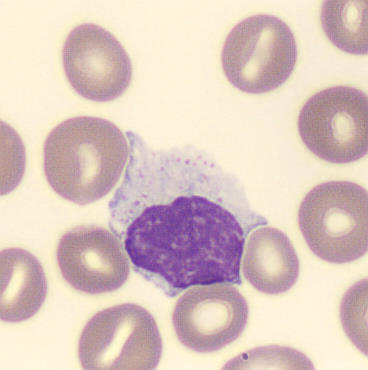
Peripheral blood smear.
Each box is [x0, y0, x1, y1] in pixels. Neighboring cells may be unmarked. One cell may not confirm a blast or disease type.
[107, 139, 258, 299]: large granular lymphocyte